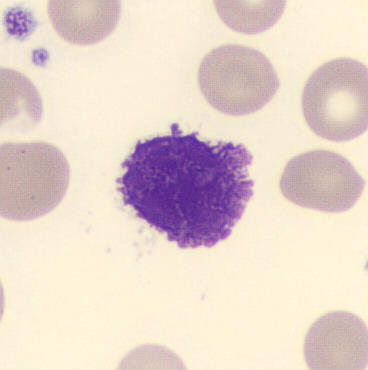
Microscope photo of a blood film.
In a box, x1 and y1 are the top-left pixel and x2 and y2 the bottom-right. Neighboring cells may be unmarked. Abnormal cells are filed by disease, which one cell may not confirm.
x1=116 y1=125 x2=256 y2=252: lysed cell